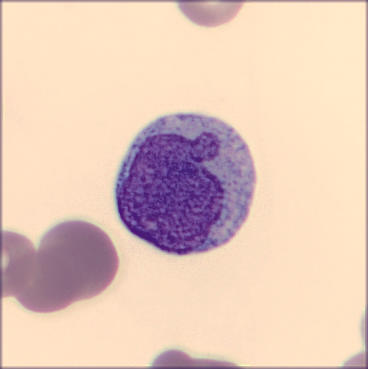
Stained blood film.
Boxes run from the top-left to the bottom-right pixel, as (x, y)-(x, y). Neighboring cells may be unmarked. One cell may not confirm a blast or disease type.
(112, 109)-(257, 256): myeloblast